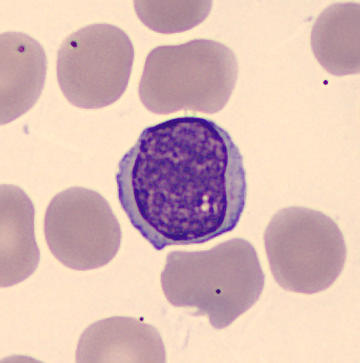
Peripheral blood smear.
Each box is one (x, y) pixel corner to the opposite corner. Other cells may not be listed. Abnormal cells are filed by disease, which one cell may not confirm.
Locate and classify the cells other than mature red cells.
Chronic lymphocytic leukemia cell: (115, 114) to (250, 252)